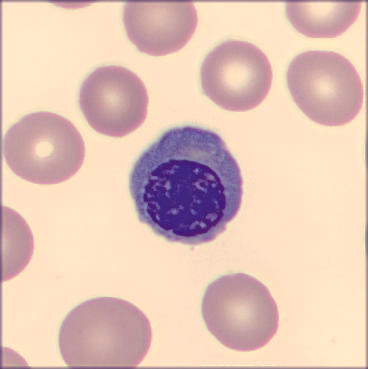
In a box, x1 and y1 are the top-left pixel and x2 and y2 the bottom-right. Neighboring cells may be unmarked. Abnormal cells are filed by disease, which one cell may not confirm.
Microscope photo of a blood film.
Erythroblast: x1=128 y1=123 x2=243 y2=246